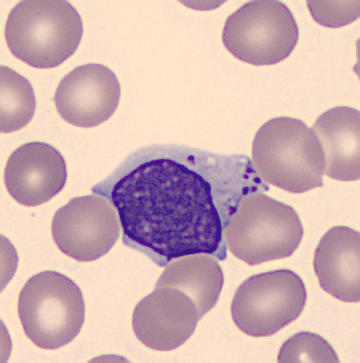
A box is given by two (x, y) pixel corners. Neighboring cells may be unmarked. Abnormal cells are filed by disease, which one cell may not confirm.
Peripheral blood smear.
(95, 140)-(246, 269): large granular lymphocyte